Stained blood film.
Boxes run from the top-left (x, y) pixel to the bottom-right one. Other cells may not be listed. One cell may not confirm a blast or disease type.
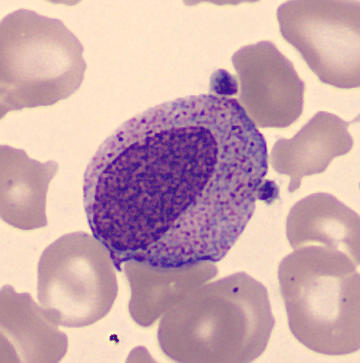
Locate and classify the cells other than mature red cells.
Promyelocyte: (81, 91) to (264, 302)